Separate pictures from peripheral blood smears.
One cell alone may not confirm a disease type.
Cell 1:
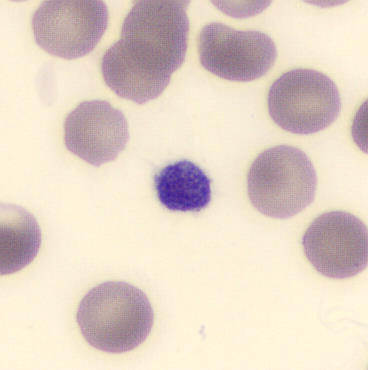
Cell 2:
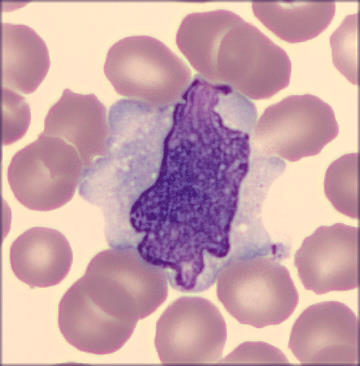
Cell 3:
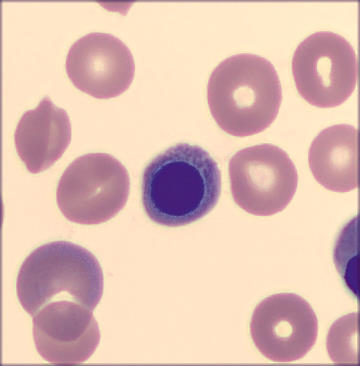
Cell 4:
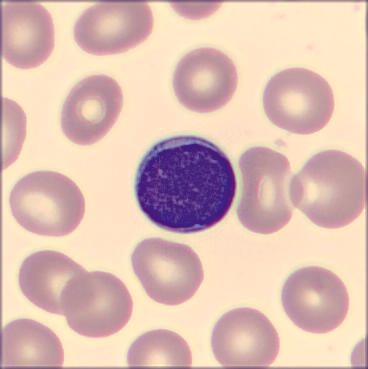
Cell 1: giant platelet
Cell 2: monocyte
Cell 3: erythroblast
Cell 4: chronic lymphocytic leukemia cell